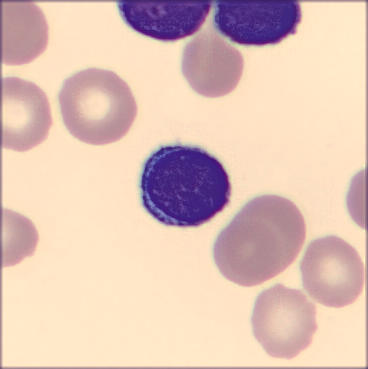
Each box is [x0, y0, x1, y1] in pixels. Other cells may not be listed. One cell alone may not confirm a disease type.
Stained blood film.
Chronic lymphocytic leukemia cell: [135, 139, 231, 228]